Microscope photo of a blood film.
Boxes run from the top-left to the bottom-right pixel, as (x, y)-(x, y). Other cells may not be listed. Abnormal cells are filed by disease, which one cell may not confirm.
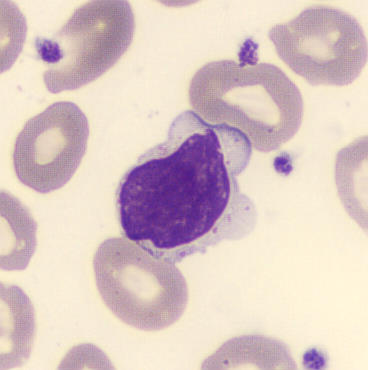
(114, 110)-(257, 263): large granular lymphocyte